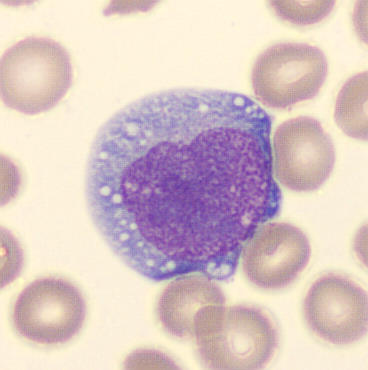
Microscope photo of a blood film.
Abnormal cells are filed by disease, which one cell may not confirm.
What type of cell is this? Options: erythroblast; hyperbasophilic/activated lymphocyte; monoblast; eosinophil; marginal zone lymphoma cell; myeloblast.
Monoblast.